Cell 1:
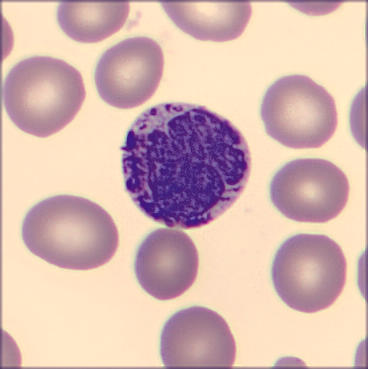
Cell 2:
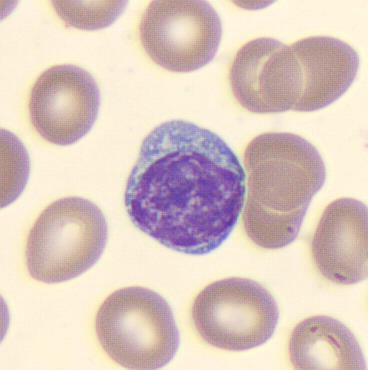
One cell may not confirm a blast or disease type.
Separate pictures from peripheral blood smears.
Cell 1: basophil
Cell 2: chronic lymphocytic leukemia cell